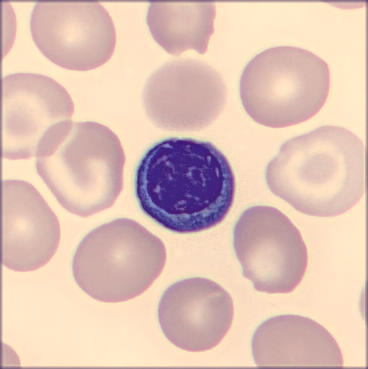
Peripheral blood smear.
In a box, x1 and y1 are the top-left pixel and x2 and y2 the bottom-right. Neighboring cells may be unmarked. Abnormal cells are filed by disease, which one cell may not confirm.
Erythroblast: x1=133 y1=135 x2=236 y2=234